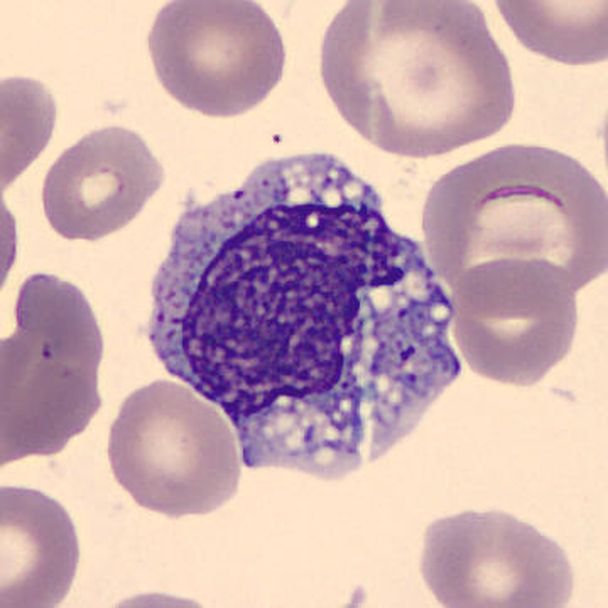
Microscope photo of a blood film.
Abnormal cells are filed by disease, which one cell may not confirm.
Cell type: monocyte.